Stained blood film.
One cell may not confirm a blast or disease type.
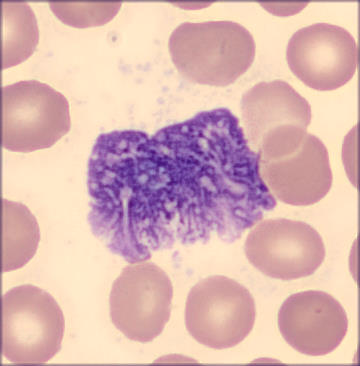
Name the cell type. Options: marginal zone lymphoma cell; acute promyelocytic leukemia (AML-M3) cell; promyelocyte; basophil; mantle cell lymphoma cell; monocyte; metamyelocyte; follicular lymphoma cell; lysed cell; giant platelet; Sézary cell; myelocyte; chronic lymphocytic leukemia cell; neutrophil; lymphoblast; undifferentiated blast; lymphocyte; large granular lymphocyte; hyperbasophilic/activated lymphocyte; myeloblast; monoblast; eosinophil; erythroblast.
The cell is a lysed cell.